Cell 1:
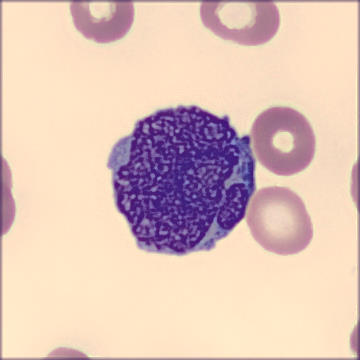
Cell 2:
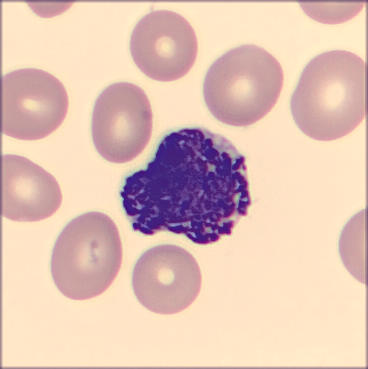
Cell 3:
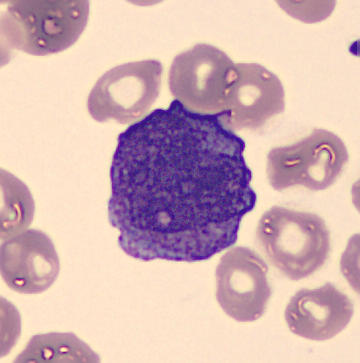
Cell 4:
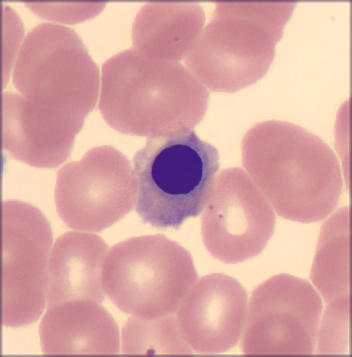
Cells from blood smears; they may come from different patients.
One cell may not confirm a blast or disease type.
Cell 1: undifferentiated blast
Cell 2: basophil
Cell 3: acute promyelocytic leukemia (AML-M3) cell
Cell 4: erythroblast